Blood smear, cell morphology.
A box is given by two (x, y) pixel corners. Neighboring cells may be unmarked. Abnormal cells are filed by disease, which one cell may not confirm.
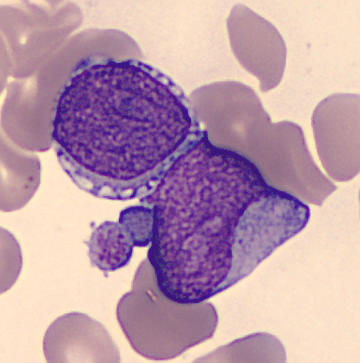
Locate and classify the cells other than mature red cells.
Myeloblast: (38, 30)-(190, 200)
Myeloblast: (135, 134)-(303, 302)